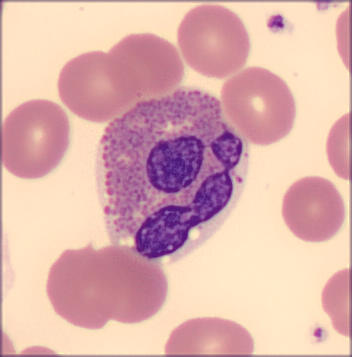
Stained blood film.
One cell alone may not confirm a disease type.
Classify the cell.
Eosinophil.